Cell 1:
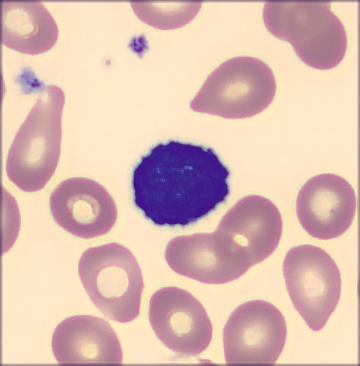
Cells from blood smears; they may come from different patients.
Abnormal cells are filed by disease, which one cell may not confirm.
Lymphocyte.
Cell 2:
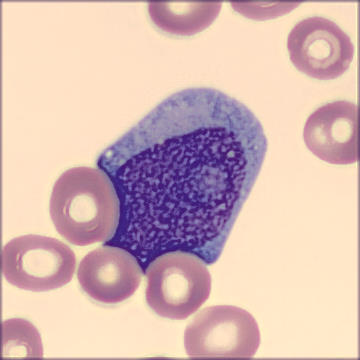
Undifferentiated blast.